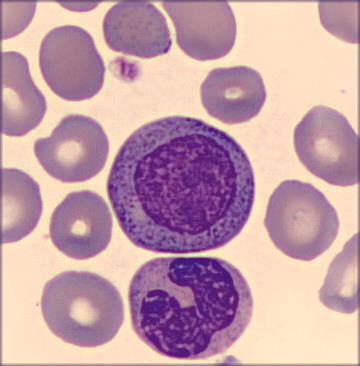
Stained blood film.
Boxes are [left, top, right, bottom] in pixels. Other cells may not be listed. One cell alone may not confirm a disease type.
[104, 260, 279, 364]: neutrophil
[105, 115, 257, 257]: myelocyte